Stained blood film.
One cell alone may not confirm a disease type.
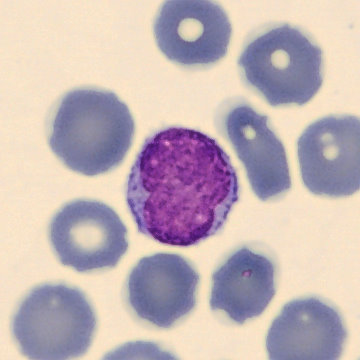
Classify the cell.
Chronic lymphocytic leukemia cell.